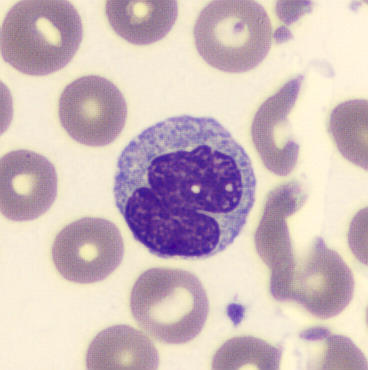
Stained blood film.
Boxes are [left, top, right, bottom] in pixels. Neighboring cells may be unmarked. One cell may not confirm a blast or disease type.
Monocyte: [111, 113, 258, 262]